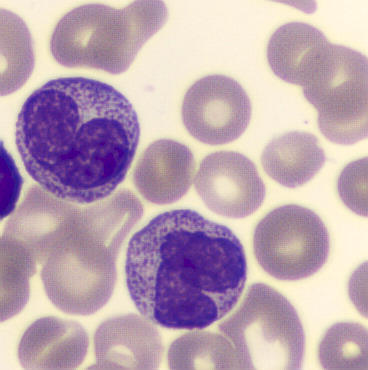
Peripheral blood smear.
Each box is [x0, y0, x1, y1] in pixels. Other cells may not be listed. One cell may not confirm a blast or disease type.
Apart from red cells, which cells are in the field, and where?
Metamyelocyte: [15, 72, 142, 205]
Metamyelocyte: [123, 206, 249, 332]